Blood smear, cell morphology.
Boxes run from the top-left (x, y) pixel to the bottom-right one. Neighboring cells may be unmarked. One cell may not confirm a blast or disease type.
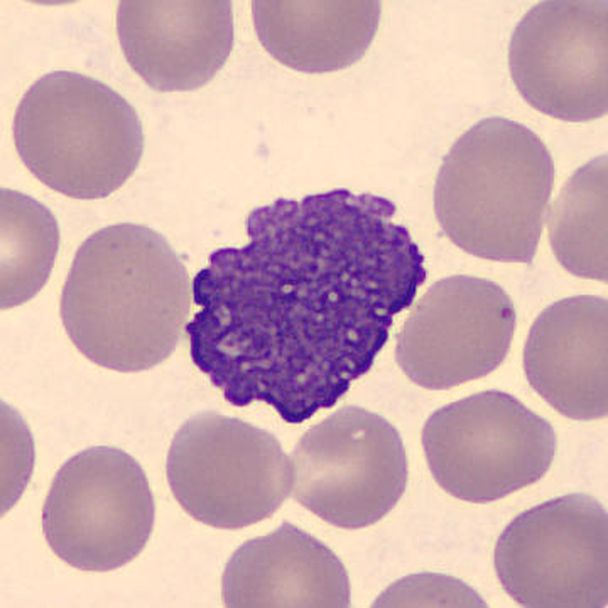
Lysed cell: (185, 186) to (424, 426)